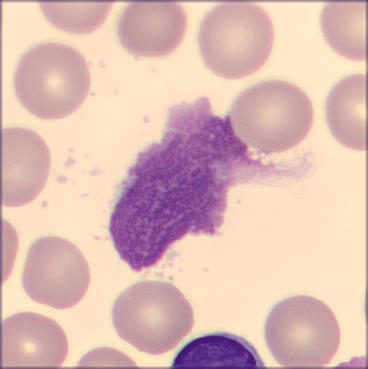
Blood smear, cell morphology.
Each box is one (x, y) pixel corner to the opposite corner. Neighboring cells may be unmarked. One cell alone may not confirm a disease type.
Lysed cell: (107, 101) to (246, 275)